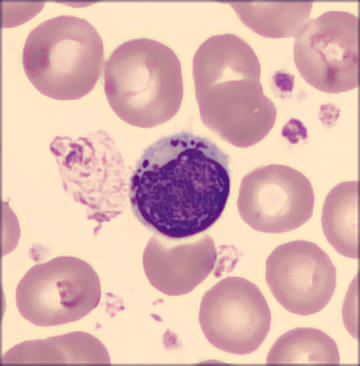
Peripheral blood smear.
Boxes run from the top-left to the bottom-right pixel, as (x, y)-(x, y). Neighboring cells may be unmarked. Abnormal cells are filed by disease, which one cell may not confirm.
(128, 132)-(231, 238): large granular lymphocyte